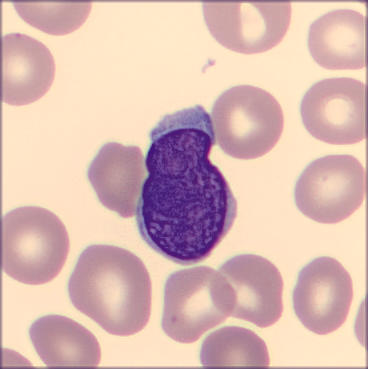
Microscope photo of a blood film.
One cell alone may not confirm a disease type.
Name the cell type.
This is a Sézary cell.